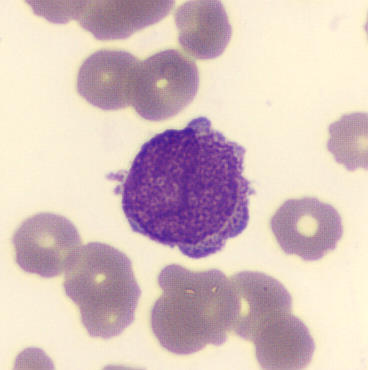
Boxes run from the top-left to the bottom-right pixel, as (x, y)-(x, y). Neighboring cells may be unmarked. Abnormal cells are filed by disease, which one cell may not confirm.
Microscope photo of a blood film.
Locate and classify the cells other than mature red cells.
Acute promyelocytic leukemia (AML-M3) cell: (120, 116)-(254, 260)